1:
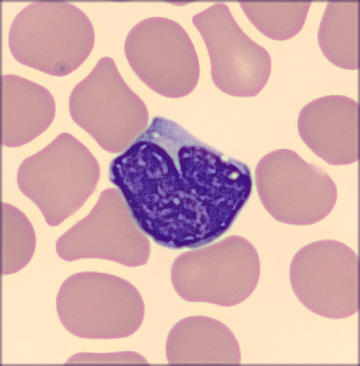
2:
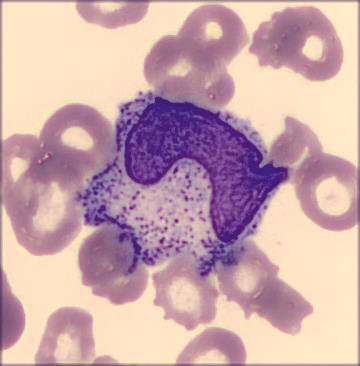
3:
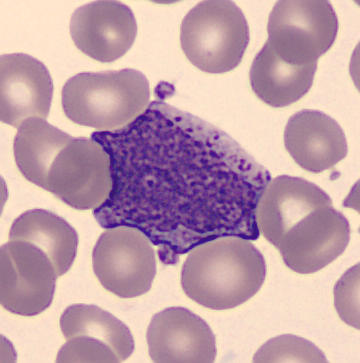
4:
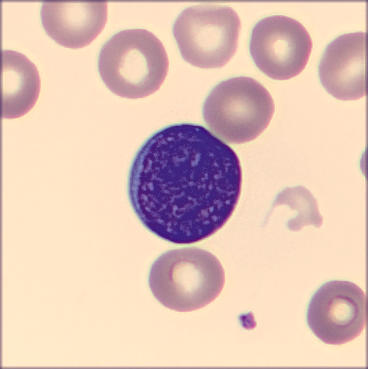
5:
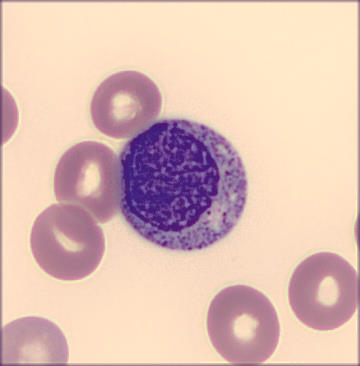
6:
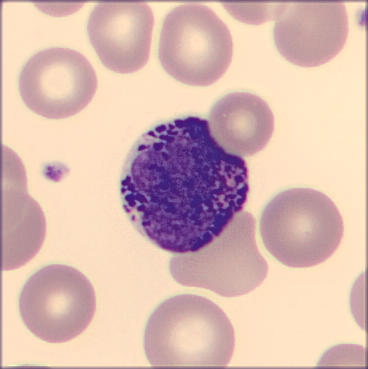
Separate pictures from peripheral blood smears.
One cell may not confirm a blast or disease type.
1: follicular lymphoma cell
2: metamyelocyte
3: promyelocyte
4: lymphoblast
5: myelocyte
6: basophil